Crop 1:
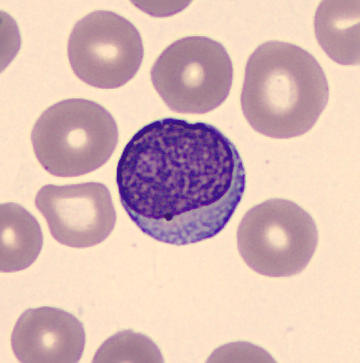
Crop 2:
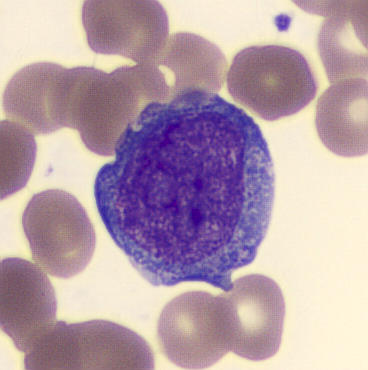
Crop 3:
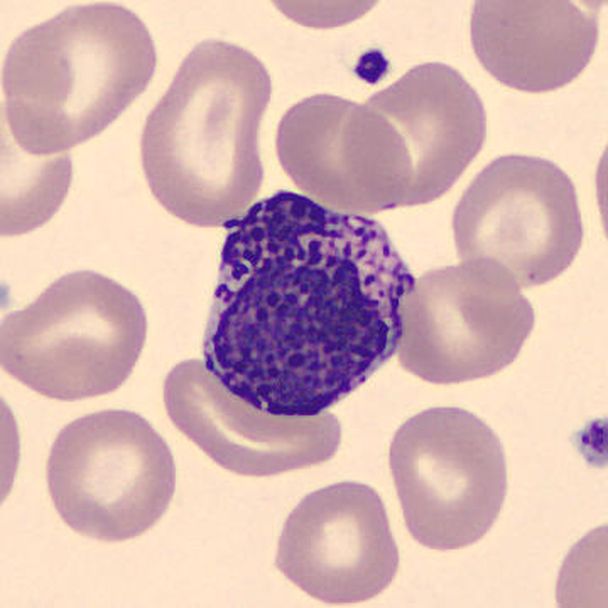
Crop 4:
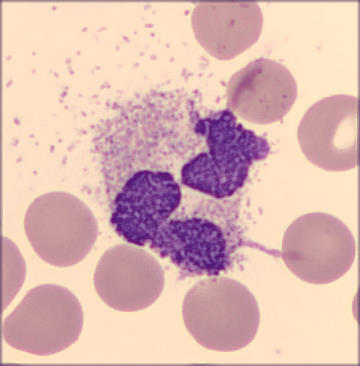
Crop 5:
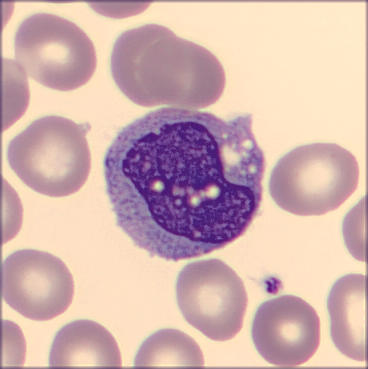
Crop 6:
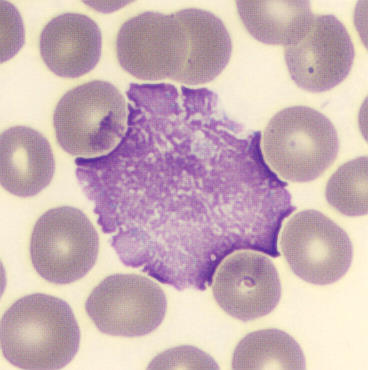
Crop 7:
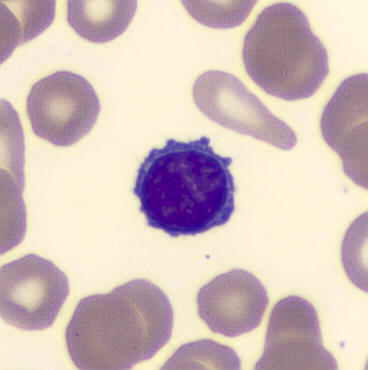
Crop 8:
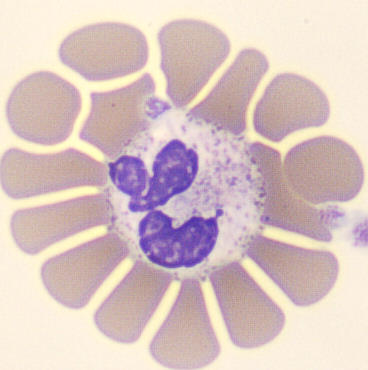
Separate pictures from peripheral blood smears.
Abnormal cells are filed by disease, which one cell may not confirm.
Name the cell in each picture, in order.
Crop 1: chronic lymphocytic leukemia cell
Crop 2: monoblast
Crop 3: basophil
Crop 4: lysed cell
Crop 5: monocyte
Crop 6: lysed cell
Crop 7: lymphocyte
Crop 8: neutrophil